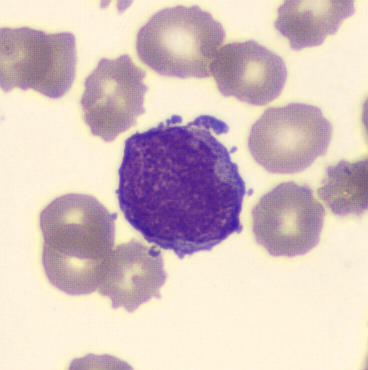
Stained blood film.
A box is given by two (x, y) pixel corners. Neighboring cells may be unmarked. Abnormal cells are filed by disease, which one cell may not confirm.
(114, 111)-(247, 258): acute promyelocytic leukemia (AML-M3) cell